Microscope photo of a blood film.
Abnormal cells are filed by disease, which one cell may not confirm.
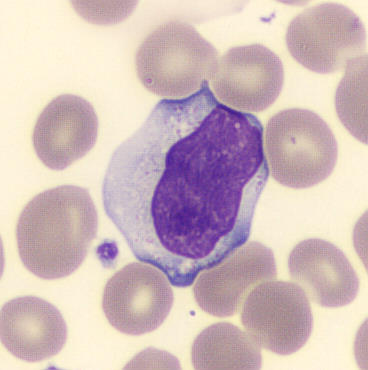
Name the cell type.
Hyperbasophilic/activated lymphocyte.